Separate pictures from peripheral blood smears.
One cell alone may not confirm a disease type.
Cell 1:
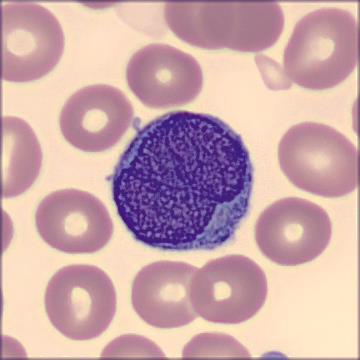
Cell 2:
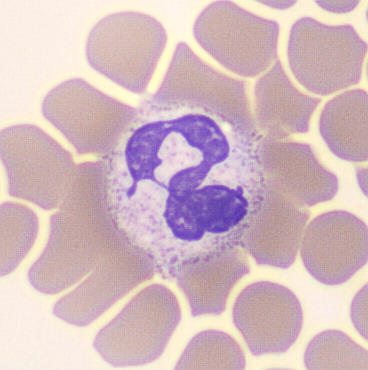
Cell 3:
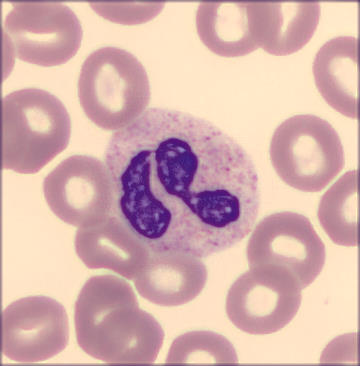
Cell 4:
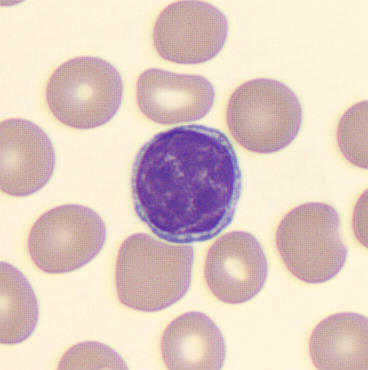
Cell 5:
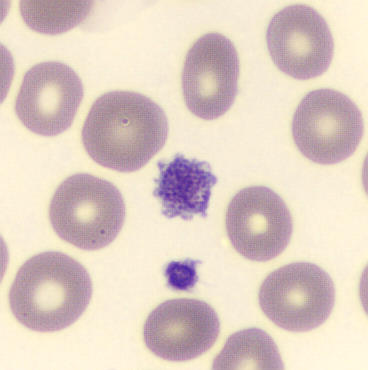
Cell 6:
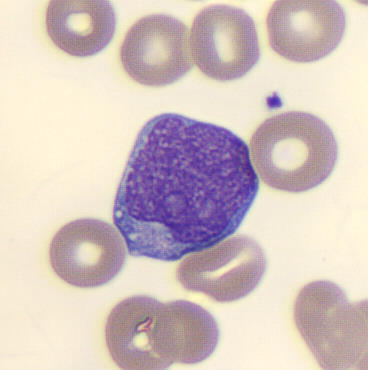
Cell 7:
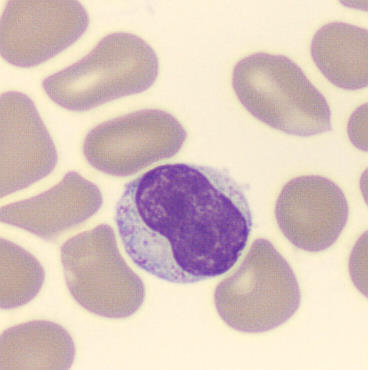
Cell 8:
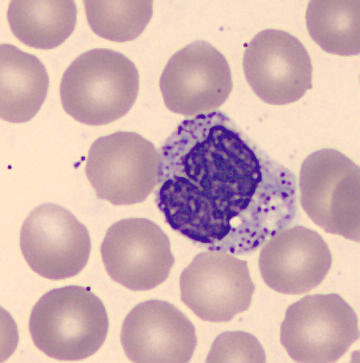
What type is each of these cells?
Cell 1: acute promyelocytic leukemia (AML-M3) cell
Cell 2: neutrophil
Cell 3: neutrophil
Cell 4: chronic lymphocytic leukemia cell
Cell 5: giant platelet
Cell 6: myeloblast
Cell 7: large granular lymphocyte
Cell 8: metamyelocyte